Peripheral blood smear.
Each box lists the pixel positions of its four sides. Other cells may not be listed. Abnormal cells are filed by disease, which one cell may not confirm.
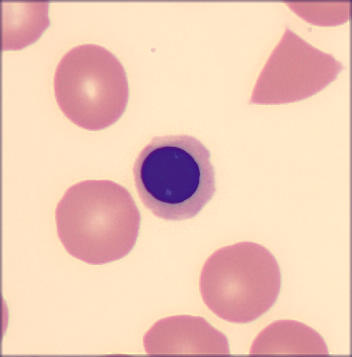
Erythroblast: left=133, top=131, right=216, bottom=221